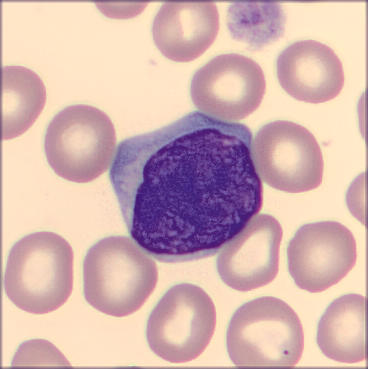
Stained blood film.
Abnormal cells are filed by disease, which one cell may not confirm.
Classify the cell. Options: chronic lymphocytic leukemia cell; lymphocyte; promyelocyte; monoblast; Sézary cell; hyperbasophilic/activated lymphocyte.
Sézary cell.